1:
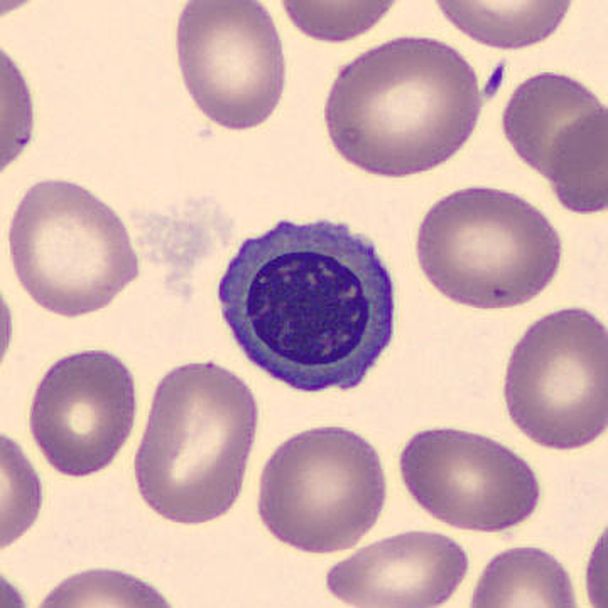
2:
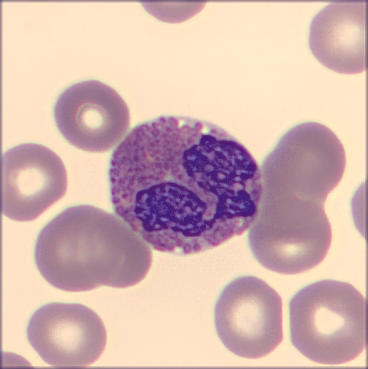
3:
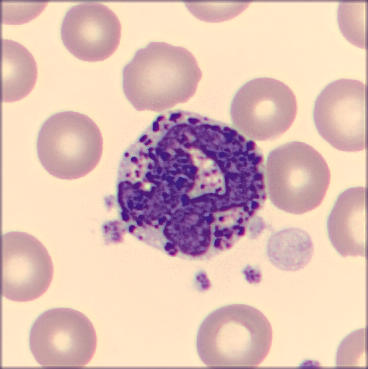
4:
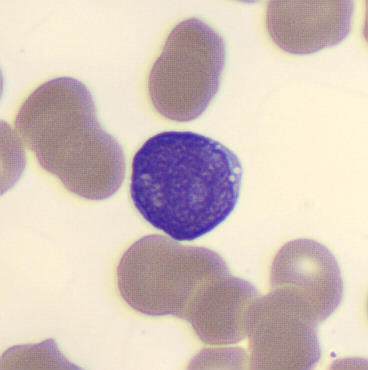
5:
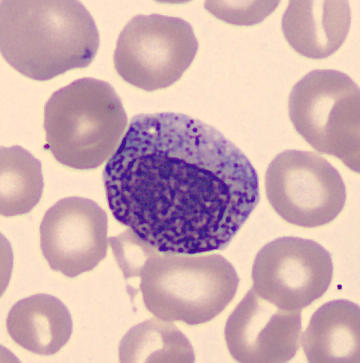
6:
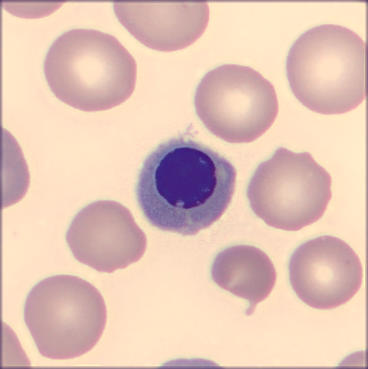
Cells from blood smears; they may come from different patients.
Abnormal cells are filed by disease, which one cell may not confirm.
1: erythroblast
2: eosinophil
3: basophil
4: undifferentiated blast
5: promyelocyte
6: erythroblast